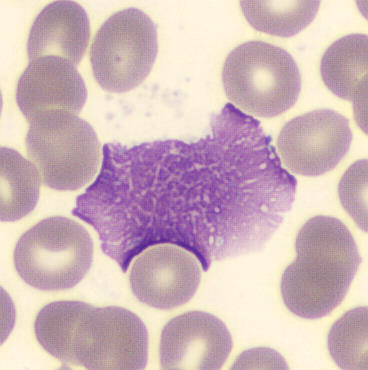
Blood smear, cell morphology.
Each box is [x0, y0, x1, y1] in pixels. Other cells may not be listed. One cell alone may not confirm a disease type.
[77, 104, 296, 275]: lysed cell